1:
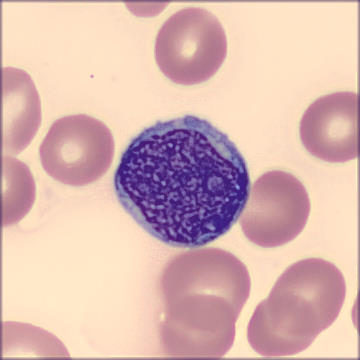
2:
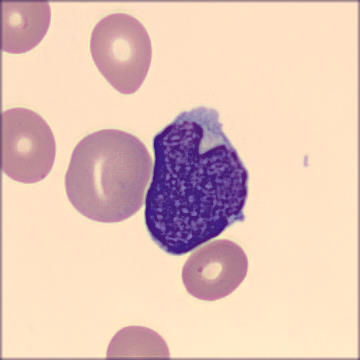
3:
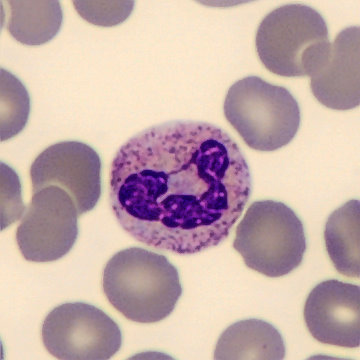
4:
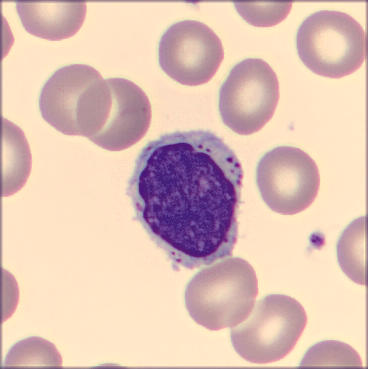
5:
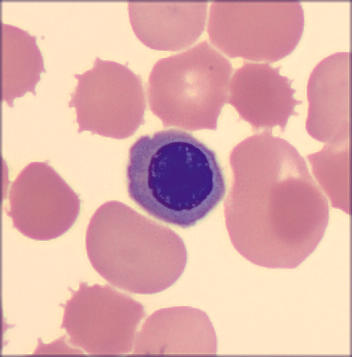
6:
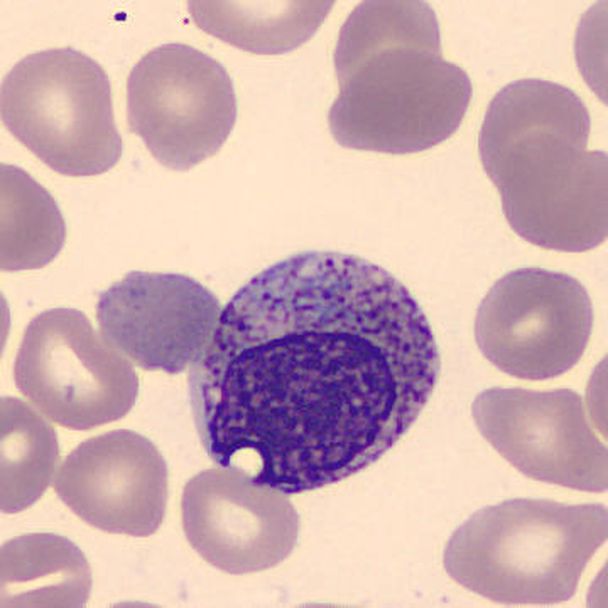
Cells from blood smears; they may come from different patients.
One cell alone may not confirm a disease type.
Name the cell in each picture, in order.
1: undifferentiated blast
2: lymphoblast
3: neutrophil
4: large granular lymphocyte
5: erythroblast
6: myelocyte